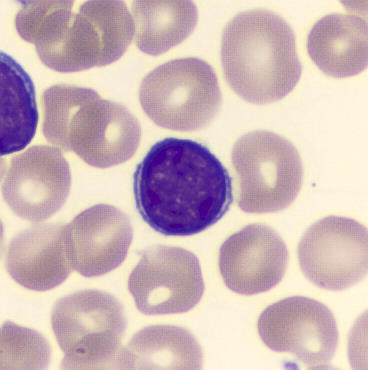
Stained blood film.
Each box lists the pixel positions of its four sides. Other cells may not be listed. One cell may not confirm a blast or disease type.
Marginal zone lymphoma cell: left=131, top=134, right=233, bottom=239